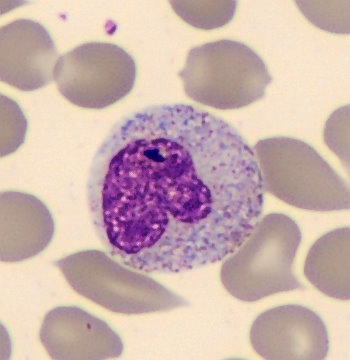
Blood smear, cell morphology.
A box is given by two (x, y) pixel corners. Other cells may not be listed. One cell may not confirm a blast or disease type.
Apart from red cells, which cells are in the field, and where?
Metamyelocyte: (82, 99)-(264, 274)